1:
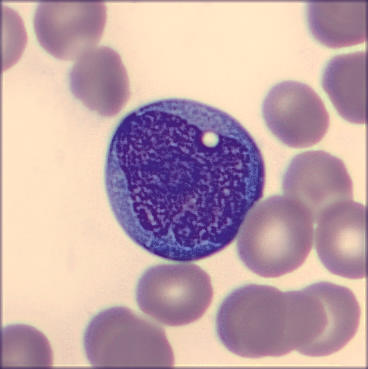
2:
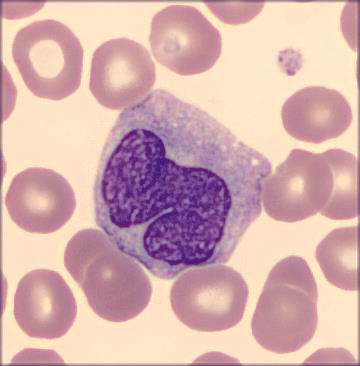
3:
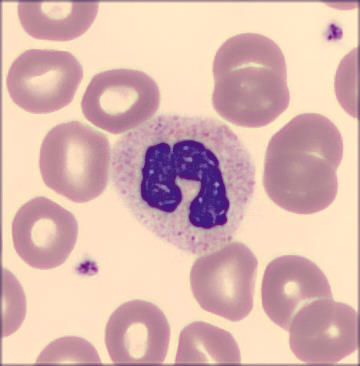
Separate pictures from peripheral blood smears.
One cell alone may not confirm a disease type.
1: hyperbasophilic/activated lymphocyte
2: monocyte
3: neutrophil